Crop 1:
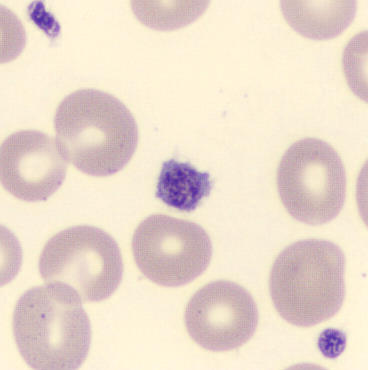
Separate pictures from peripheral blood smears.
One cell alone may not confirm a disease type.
Giant platelet.
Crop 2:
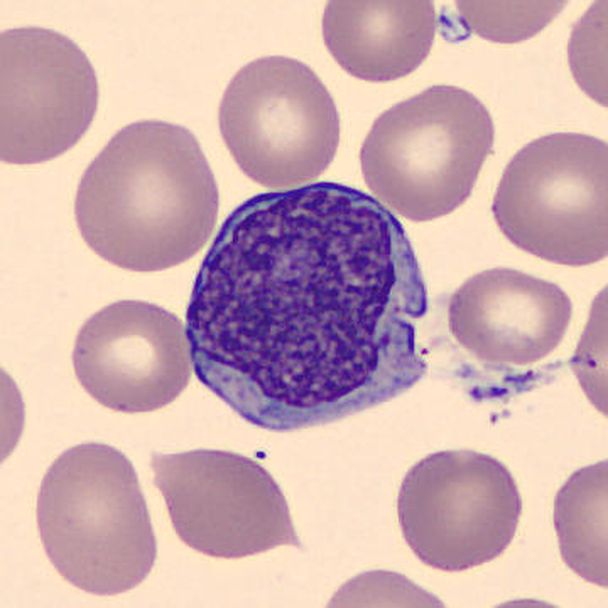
Lymphocyte.
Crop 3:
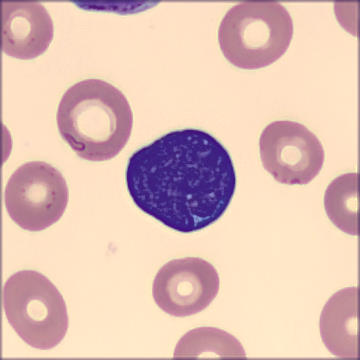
Lymphoblast.